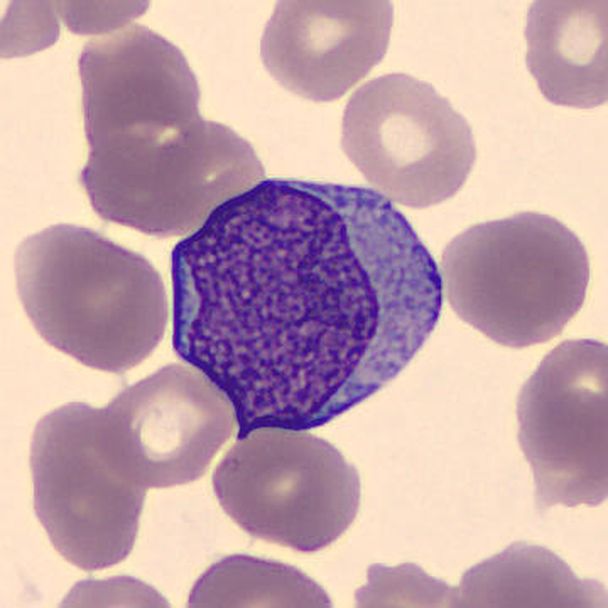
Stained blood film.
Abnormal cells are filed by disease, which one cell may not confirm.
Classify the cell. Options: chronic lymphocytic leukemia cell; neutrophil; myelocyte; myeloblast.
Myeloblast.